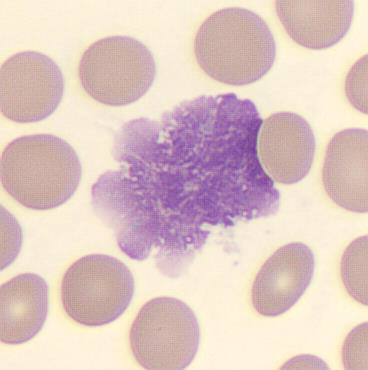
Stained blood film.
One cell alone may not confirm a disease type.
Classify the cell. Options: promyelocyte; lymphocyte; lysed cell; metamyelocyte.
Lysed cell.